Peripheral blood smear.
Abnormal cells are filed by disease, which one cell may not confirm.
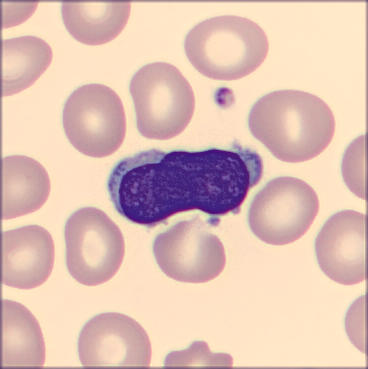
The cell is a Sézary cell.